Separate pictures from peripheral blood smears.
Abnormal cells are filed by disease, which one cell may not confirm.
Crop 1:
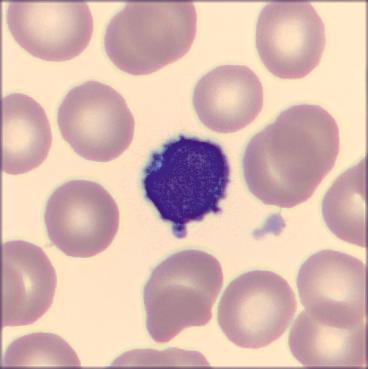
Lymphocyte.
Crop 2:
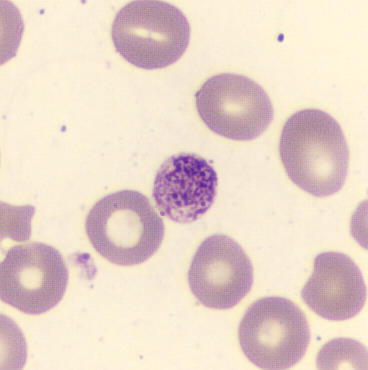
Giant platelet.
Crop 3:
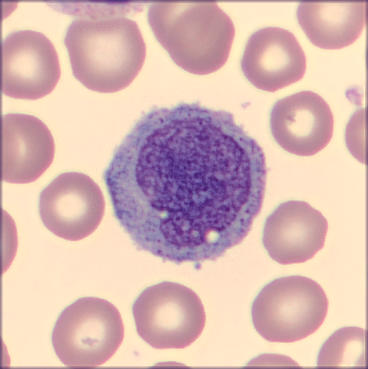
Monocyte.